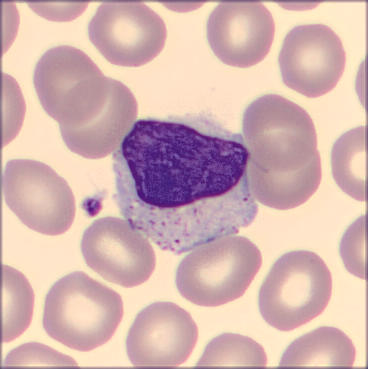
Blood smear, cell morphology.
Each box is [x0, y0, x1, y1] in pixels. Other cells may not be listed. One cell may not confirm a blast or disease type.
Large granular lymphocyte: [112, 112, 258, 258]